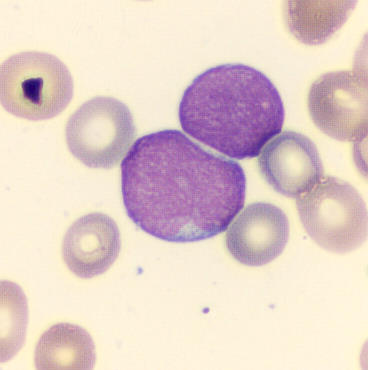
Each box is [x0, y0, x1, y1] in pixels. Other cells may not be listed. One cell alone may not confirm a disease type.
Stained blood film.
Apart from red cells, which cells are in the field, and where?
Lymphoblast: [117, 127, 247, 246]
Lymphoblast: [177, 60, 284, 159]